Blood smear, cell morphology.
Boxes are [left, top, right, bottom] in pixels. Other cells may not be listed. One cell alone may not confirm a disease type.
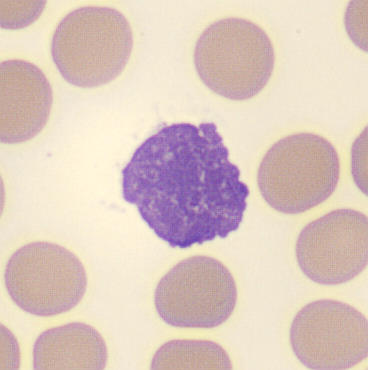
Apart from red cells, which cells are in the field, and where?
Lysed cell: [120, 117, 251, 250]